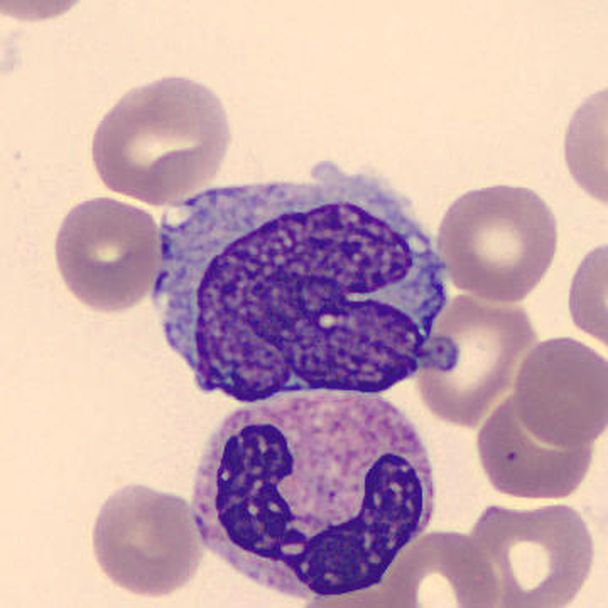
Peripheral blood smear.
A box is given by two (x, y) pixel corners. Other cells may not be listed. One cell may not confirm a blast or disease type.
(155, 161)-(446, 410): monocyte
(188, 383)-(438, 605): neutrophil